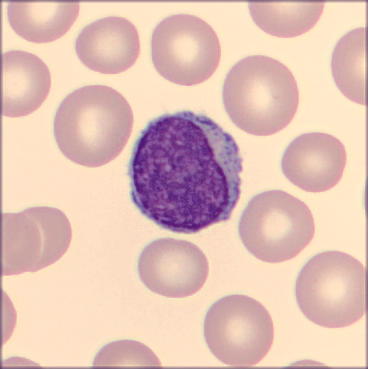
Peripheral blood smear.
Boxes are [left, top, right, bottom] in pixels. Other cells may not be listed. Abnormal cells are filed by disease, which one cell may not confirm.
Marginal zone lymphoma cell: [127, 107, 243, 234]